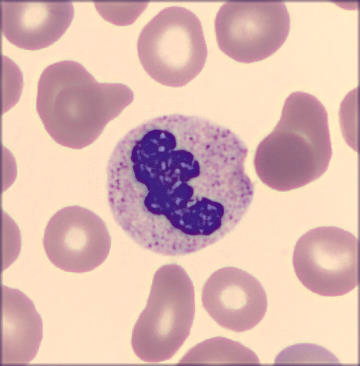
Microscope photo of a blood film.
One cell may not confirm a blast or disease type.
Cell type: neutrophil.